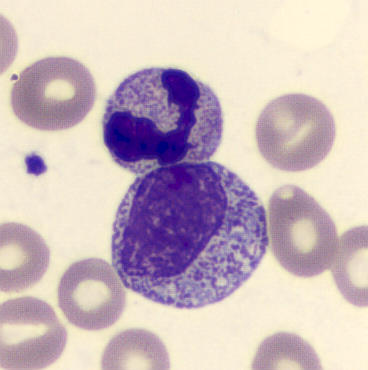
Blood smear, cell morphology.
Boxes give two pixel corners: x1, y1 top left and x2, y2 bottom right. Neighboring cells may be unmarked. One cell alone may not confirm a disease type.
Neutrophil: x1=56 y1=44 x2=245 y2=158
Myelocyte: x1=107 y1=156 x2=270 y2=311